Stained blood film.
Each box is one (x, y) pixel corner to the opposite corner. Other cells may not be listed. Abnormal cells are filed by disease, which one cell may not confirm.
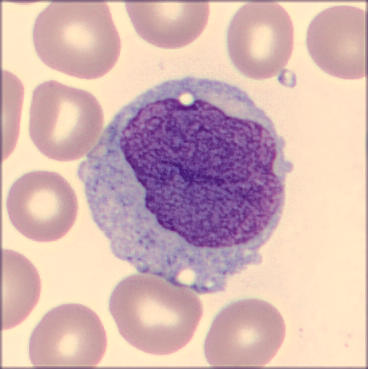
Monoblast: (80, 75) to (288, 296)